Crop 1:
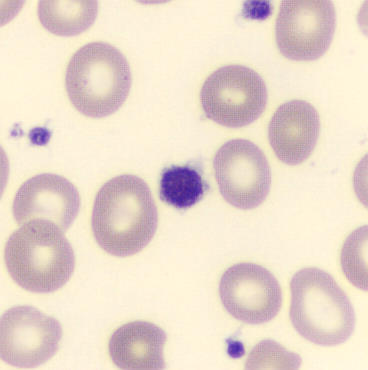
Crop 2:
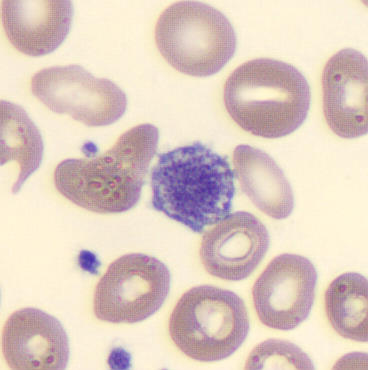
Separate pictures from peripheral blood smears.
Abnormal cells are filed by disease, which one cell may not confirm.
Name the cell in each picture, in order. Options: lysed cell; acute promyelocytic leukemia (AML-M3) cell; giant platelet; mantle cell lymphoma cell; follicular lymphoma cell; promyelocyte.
Crop 1: giant platelet
Crop 2: giant platelet